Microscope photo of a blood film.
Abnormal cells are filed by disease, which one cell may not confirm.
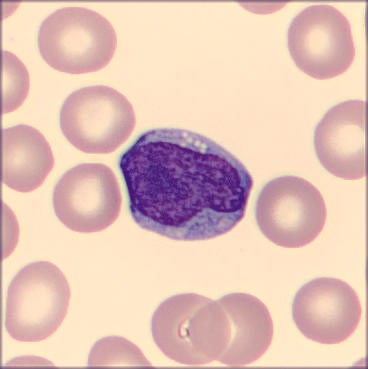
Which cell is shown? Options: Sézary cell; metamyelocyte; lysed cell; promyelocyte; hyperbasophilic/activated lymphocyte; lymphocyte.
The cell is a lymphocyte.